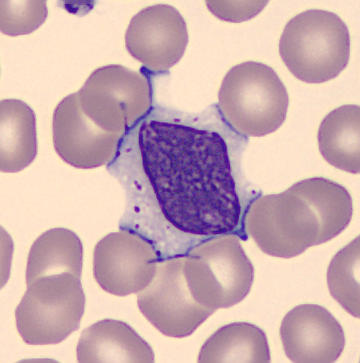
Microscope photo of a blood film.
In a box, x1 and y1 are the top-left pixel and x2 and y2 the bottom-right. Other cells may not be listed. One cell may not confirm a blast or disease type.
Large granular lymphocyte: x1=105 y1=102 x2=246 y2=262